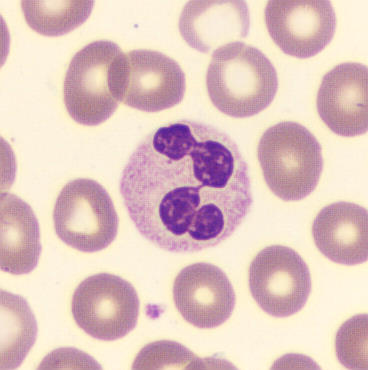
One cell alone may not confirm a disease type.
Blood smear, cell morphology.
Neutrophil.